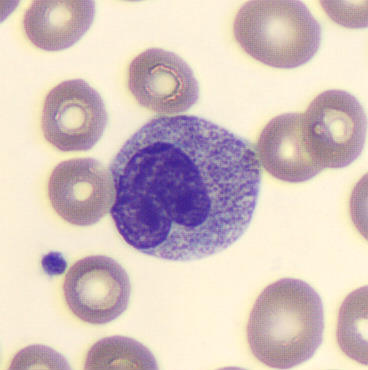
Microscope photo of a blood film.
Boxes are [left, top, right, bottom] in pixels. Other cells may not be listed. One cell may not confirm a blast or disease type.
Metamyelocyte: [100, 110, 268, 268]